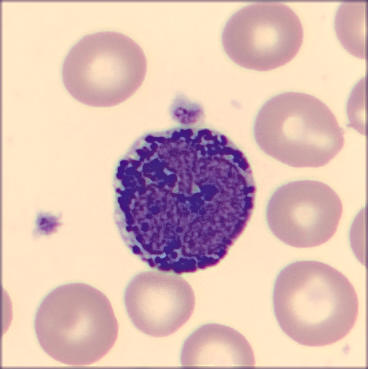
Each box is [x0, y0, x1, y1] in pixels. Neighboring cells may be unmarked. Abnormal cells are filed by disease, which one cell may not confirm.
Stained blood film.
Basophil: [110, 122, 256, 274]